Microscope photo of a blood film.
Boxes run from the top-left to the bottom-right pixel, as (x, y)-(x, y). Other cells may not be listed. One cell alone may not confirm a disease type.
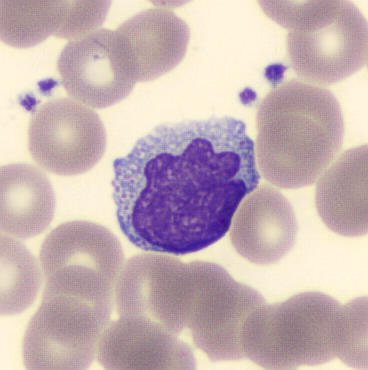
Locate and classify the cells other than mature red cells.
Lymphocyte: (108, 118)-(258, 258)